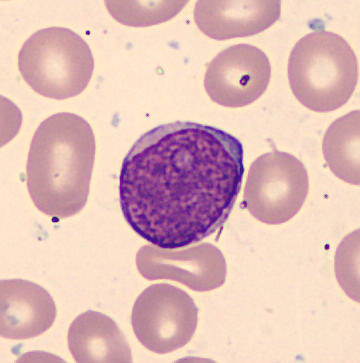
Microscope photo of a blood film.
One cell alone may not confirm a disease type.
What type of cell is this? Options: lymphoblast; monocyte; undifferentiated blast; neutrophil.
This is a lymphoblast.